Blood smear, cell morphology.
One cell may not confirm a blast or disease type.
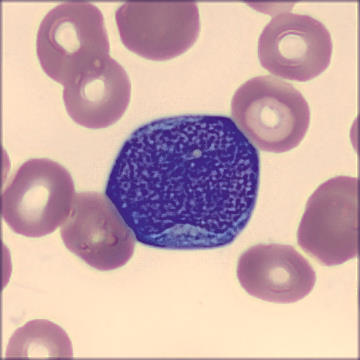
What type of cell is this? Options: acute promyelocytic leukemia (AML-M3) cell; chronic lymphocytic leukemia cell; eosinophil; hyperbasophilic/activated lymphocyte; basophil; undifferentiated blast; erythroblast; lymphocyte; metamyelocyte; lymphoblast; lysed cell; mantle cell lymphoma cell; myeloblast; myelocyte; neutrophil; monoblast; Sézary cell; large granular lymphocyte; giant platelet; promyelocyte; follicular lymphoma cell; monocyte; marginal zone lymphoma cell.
Undifferentiated blast.